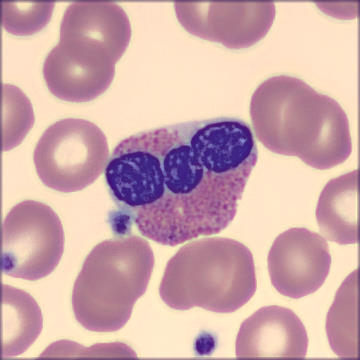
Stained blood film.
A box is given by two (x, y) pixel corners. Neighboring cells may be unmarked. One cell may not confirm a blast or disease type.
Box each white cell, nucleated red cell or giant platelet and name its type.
Eosinophil: (104, 115)-(259, 247)